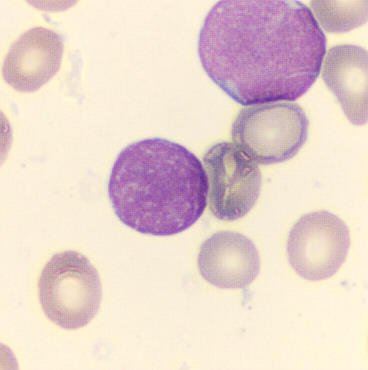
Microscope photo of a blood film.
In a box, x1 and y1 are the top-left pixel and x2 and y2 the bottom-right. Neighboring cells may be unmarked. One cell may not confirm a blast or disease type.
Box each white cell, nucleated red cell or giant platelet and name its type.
Lymphoblast: x1=107 y1=134 x2=209 y2=239